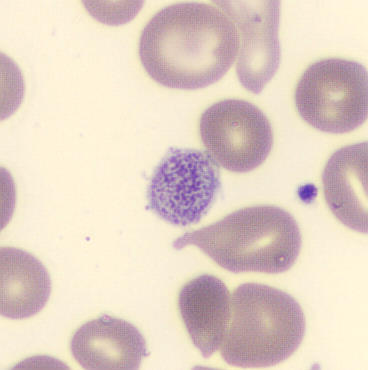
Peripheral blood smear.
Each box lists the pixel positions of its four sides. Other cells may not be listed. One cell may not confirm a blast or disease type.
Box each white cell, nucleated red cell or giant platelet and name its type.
Giant platelet: left=143, top=146, right=222, bottom=227